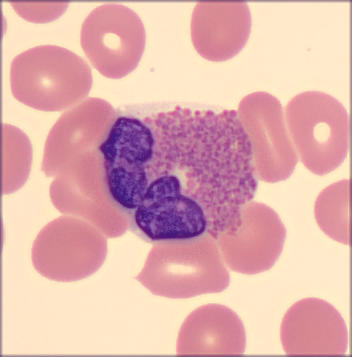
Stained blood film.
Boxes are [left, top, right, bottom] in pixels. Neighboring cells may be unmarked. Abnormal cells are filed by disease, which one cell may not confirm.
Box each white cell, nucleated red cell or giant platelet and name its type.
Eosinophil: [99, 96, 258, 246]